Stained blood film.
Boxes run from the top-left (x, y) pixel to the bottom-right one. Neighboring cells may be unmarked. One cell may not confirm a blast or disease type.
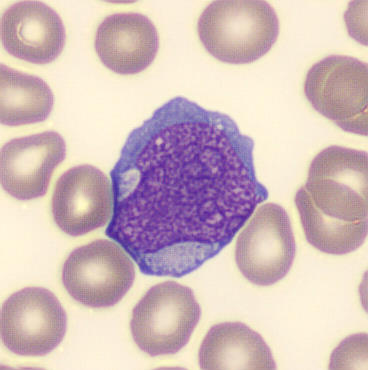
Lymphoblast: (98, 93) to (268, 280)